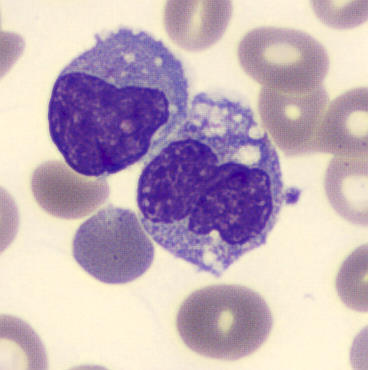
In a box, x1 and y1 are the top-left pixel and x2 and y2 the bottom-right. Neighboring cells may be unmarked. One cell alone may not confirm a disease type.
Blood smear, cell morphology.
Monocyte: x1=38 y1=37 x2=154 y2=172
Monocyte: x1=135 y1=90 x2=284 y2=281